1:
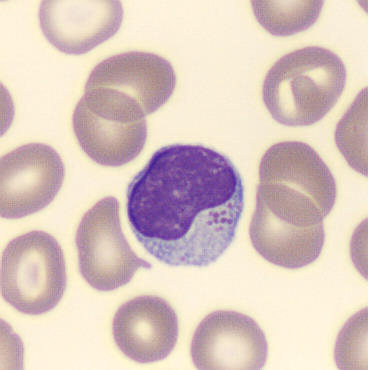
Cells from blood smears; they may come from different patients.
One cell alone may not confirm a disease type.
Large granular lymphocyte.
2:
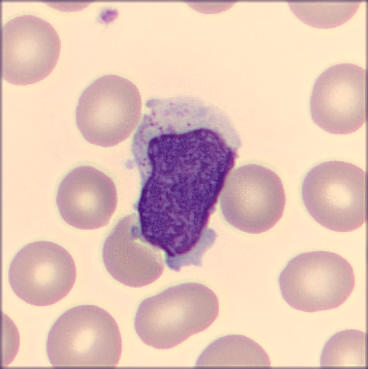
Large granular lymphocyte.
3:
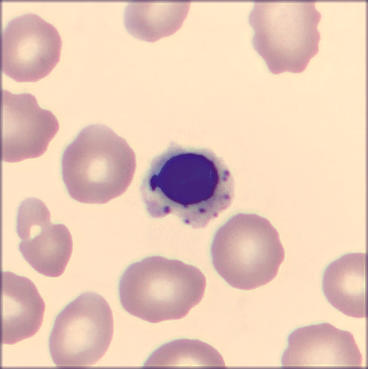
Erythroblast.
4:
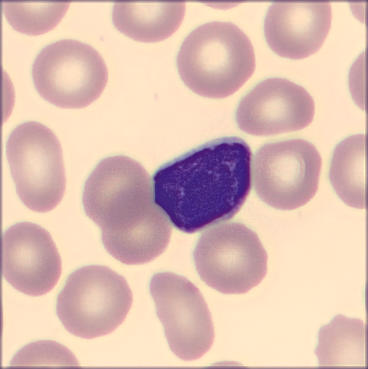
Chronic lymphocytic leukemia cell.
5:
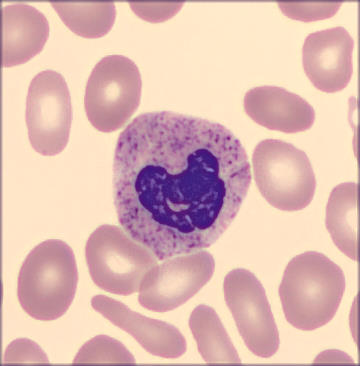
Neutrophil.
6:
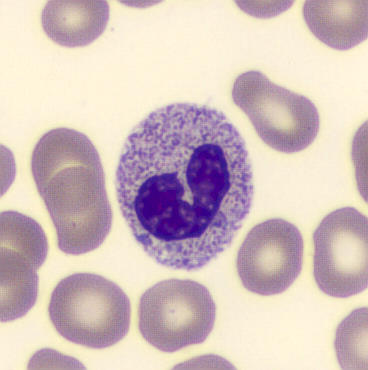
Neutrophil.
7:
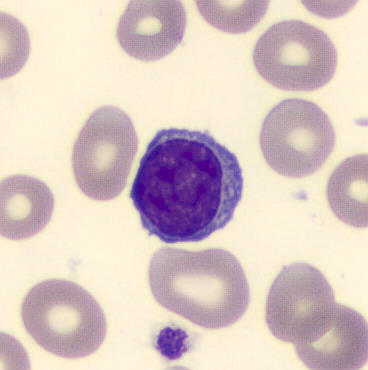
Lymphocyte.
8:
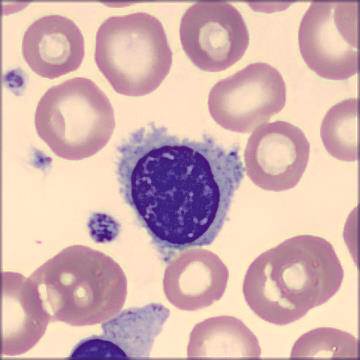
Large granular lymphocyte.